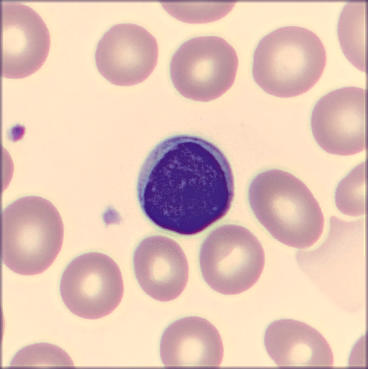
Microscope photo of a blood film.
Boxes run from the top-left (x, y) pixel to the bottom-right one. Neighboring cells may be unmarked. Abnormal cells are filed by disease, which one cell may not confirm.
Chronic lymphocytic leukemia cell: (135, 132) to (234, 235)